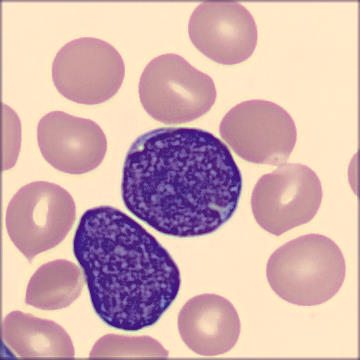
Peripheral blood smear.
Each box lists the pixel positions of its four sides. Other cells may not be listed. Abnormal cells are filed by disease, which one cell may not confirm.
left=73, top=205, right=182, bottom=330: undifferentiated blast
left=120, top=124, right=243, bottom=239: undifferentiated blast